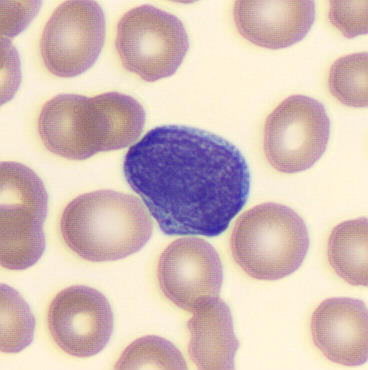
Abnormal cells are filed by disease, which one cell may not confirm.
Microscope photo of a blood film.
Classified as a lymphoblast.